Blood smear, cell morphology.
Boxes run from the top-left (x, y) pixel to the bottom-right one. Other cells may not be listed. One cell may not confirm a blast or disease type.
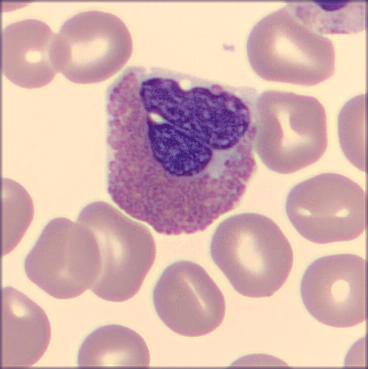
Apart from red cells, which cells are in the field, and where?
Eosinophil: (101, 63) to (258, 237)
Eosinophil: (276, 0) to (364, 36)